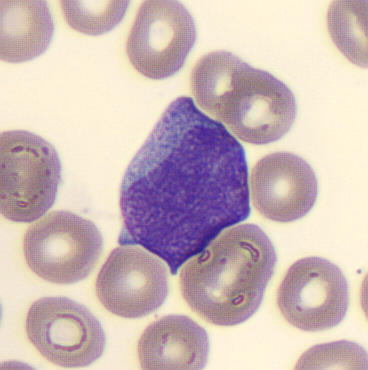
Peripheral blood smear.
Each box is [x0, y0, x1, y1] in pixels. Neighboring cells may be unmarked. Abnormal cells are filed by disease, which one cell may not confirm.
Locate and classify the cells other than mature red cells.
Myeloblast: [113, 92, 254, 274]